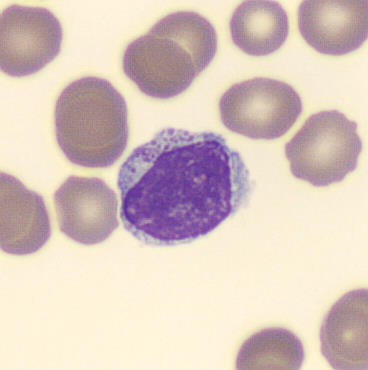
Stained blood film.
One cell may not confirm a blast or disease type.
The cell is a large granular lymphocyte.